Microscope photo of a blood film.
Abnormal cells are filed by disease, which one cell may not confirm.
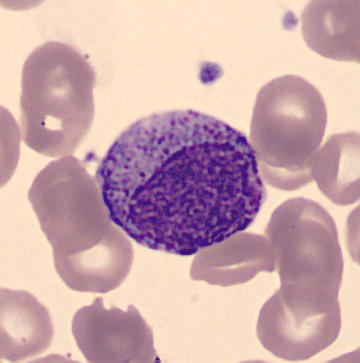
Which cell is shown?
Myelocyte.